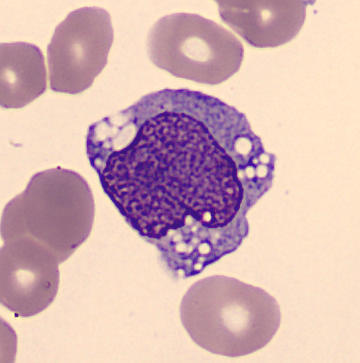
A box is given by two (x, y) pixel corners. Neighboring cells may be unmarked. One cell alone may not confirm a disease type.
Stained blood film.
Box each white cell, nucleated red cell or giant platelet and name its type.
Monoblast: (84, 84)-(272, 282)